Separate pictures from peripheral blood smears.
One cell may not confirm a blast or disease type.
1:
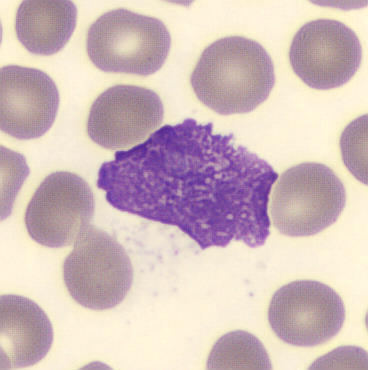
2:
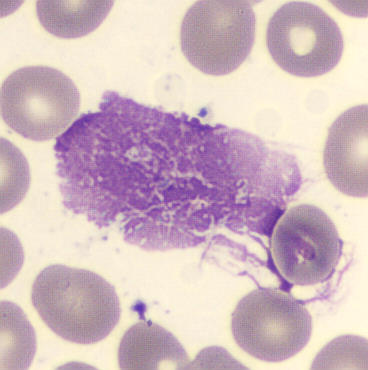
1: lysed cell
2: lysed cell